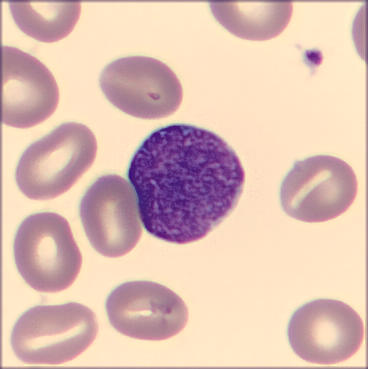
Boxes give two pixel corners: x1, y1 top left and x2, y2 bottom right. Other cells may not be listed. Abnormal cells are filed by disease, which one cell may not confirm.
Microscope photo of a blood film.
x1=126 y1=121 x2=244 y2=244: lymphoblast